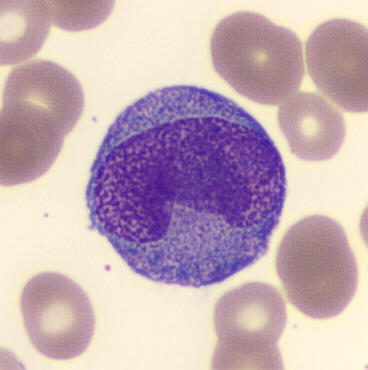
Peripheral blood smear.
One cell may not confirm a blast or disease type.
This is a monoblast.